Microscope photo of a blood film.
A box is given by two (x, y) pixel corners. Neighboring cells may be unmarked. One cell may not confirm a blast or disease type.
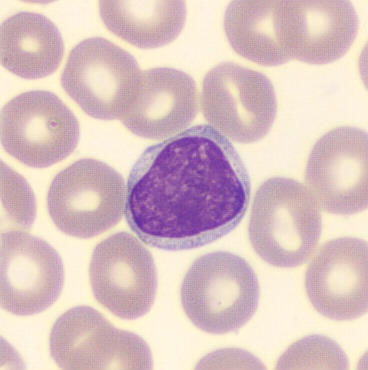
(124, 123)-(252, 253): lymphocyte